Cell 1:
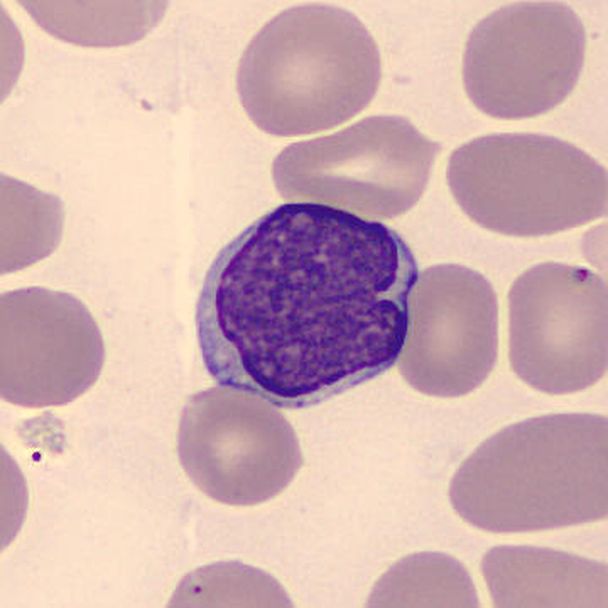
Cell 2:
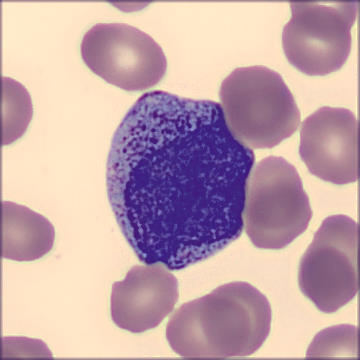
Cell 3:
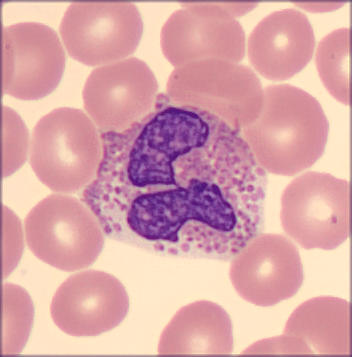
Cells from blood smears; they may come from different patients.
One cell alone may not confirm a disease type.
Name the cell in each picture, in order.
Cell 1: marginal zone lymphoma cell
Cell 2: acute promyelocytic leukemia (AML-M3) cell
Cell 3: eosinophil